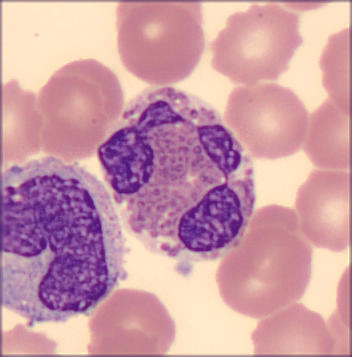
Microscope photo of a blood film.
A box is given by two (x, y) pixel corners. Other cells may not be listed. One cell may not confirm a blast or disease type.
Eosinophil: (0, 155)-(127, 322)
Eosinophil: (96, 85)-(257, 267)